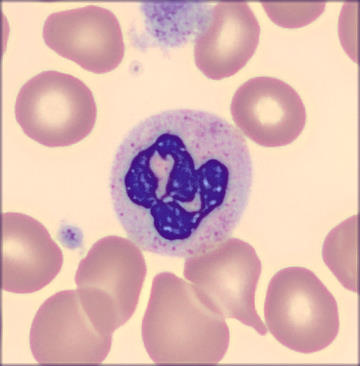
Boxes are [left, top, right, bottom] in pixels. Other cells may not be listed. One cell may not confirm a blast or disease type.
Blood smear, cell morphology.
Neutrophil: [108, 105, 253, 257]